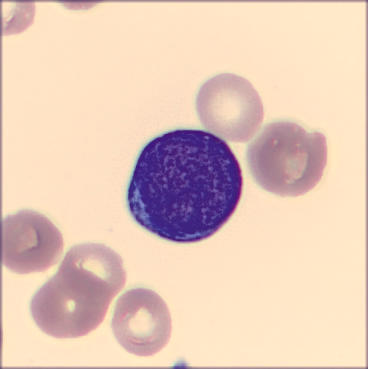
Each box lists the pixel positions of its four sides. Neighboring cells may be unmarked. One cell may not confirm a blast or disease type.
Microscope photo of a blood film.
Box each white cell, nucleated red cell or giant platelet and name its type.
Lymphoblast: left=125, top=125, right=242, bottom=246